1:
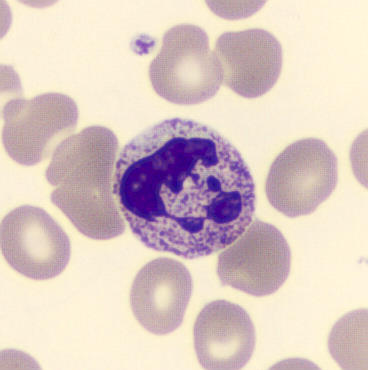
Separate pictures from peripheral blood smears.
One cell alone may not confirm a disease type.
Neutrophil.
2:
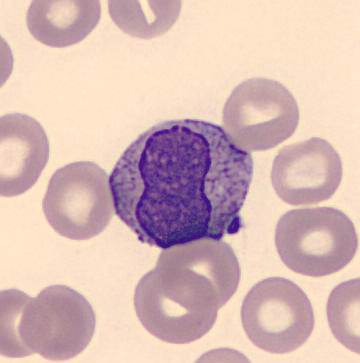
Metamyelocyte.
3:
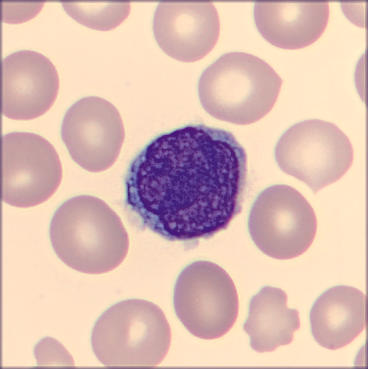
Sézary cell.
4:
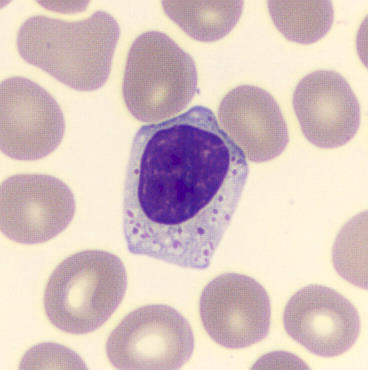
Large granular lymphocyte.
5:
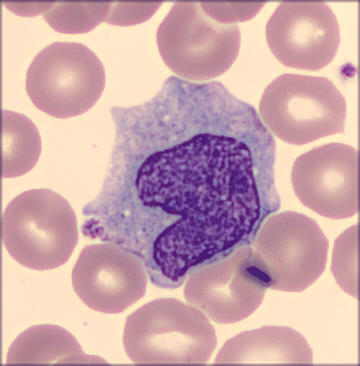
Monocyte.
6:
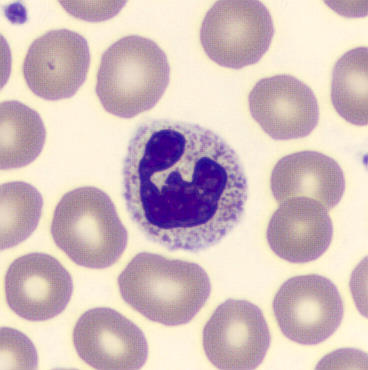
Neutrophil.
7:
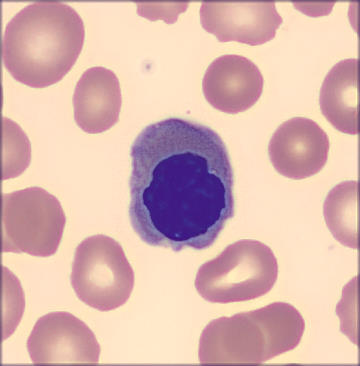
Erythroblast.
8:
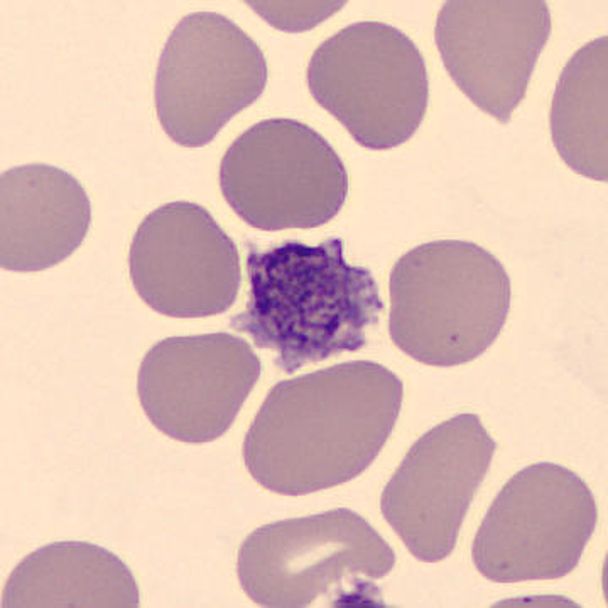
Giant platelet.